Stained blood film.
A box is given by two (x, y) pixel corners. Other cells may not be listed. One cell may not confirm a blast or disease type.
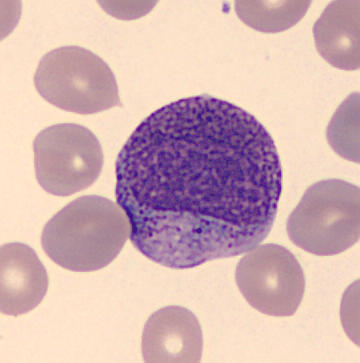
(112, 92)-(283, 271): promyelocyte